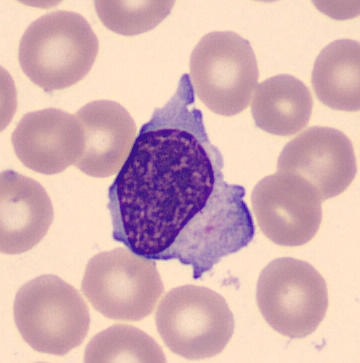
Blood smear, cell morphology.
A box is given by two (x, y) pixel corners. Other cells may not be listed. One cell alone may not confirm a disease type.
(106, 74)-(251, 278): hyperbasophilic/activated lymphocyte